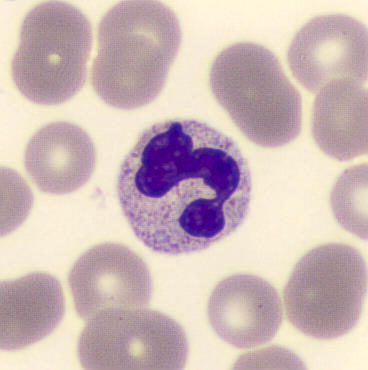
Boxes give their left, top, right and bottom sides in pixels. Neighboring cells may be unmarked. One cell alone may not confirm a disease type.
Stained blood film.
left=114, top=116, right=255, bottom=259: neutrophil